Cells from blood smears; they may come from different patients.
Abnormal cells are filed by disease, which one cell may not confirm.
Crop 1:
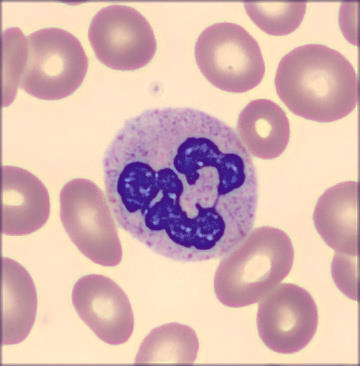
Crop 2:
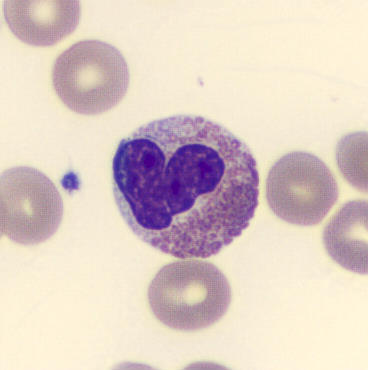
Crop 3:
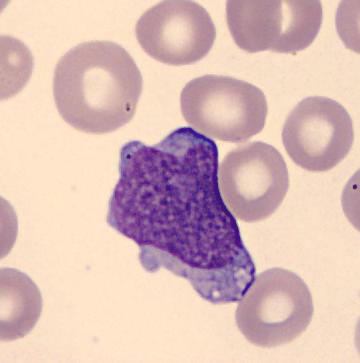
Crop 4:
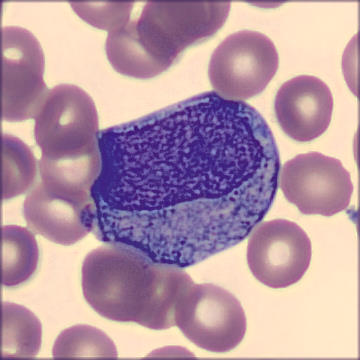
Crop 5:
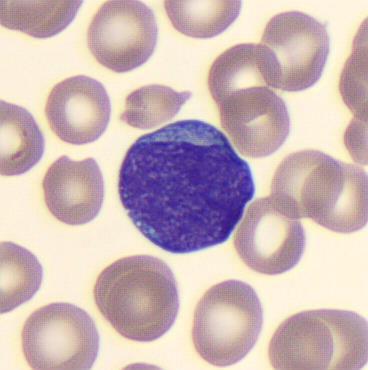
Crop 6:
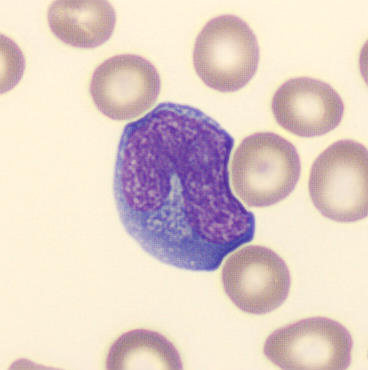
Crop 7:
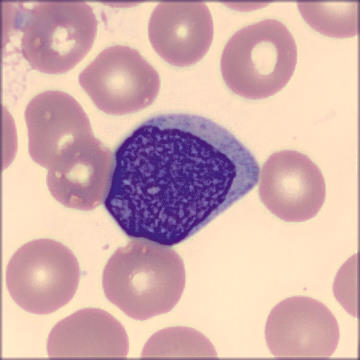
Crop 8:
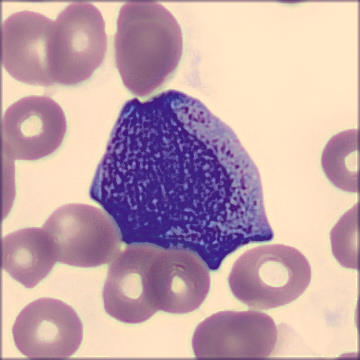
Crop 1: neutrophil
Crop 2: eosinophil
Crop 3: lymphoblast
Crop 4: acute promyelocytic leukemia (AML-M3) cell
Crop 5: mantle cell lymphoma cell
Crop 6: hyperbasophilic/activated lymphocyte
Crop 7: undifferentiated blast
Crop 8: acute promyelocytic leukemia (AML-M3) cell